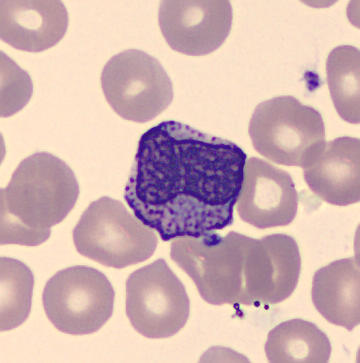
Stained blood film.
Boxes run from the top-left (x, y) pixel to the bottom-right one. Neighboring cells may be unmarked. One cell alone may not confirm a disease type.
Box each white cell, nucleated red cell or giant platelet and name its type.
Metamyelocyte: (123, 117) to (247, 243)